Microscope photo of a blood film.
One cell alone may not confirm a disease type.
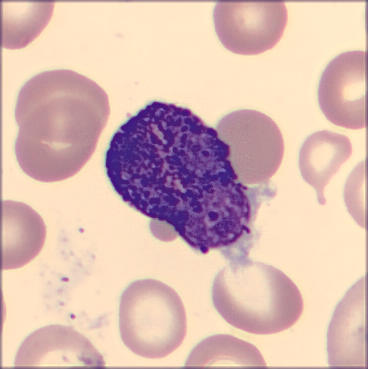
The cell is a basophil.